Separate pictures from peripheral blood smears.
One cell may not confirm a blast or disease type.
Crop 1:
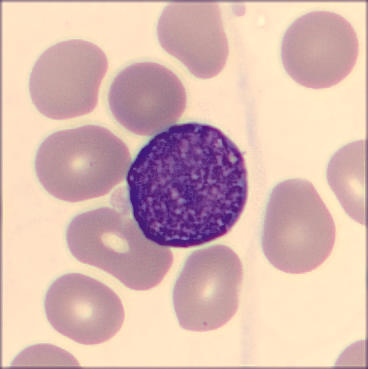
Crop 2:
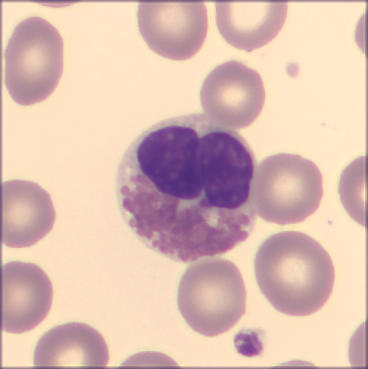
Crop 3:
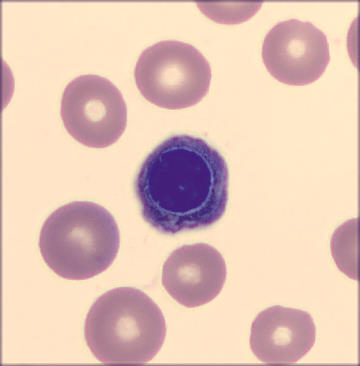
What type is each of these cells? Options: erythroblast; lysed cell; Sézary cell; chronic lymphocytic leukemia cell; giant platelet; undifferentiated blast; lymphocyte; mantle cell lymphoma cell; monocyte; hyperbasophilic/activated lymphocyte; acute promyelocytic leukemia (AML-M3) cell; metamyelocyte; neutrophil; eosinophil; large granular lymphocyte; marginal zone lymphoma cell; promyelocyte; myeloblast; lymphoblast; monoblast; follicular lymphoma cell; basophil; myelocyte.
Crop 1: lymphoblast
Crop 2: eosinophil
Crop 3: erythroblast